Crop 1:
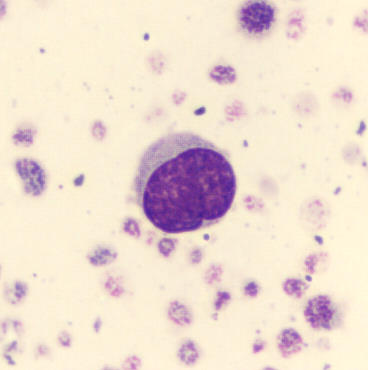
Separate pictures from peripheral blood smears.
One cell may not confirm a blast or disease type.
Sézary cell.
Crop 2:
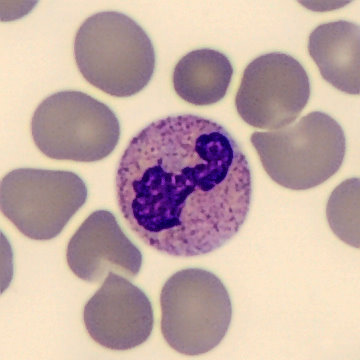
Neutrophil.
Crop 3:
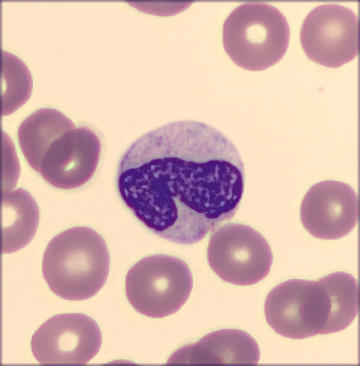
Neutrophil.
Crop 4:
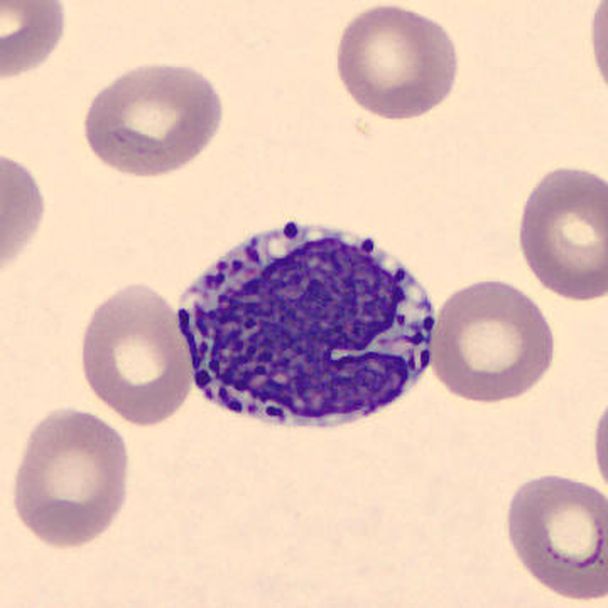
Basophil.